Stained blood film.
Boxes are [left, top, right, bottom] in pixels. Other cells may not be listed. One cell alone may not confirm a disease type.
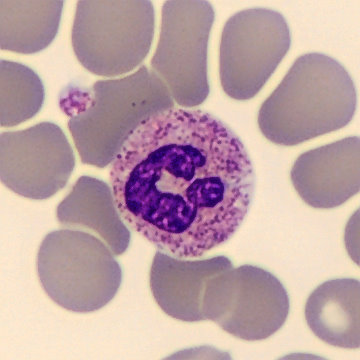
Neutrophil: [108, 106, 259, 260]